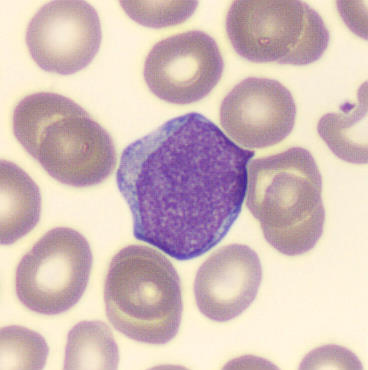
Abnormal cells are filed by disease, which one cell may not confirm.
Blood smear, cell morphology.
Undifferentiated blast.